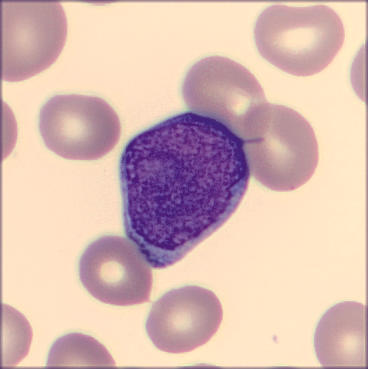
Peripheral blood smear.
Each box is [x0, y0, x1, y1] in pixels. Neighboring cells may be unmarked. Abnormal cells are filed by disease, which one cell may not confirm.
Myeloblast: [114, 110, 251, 266]